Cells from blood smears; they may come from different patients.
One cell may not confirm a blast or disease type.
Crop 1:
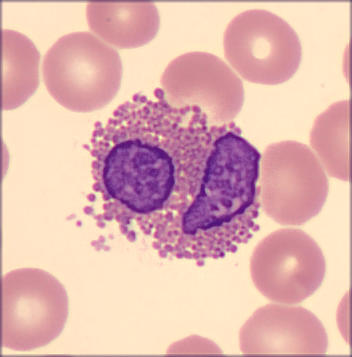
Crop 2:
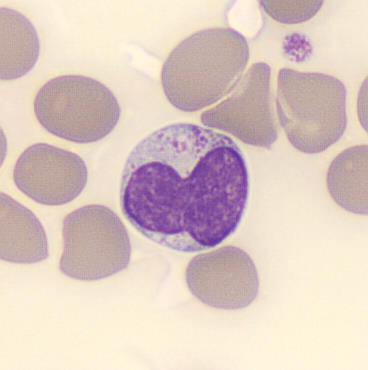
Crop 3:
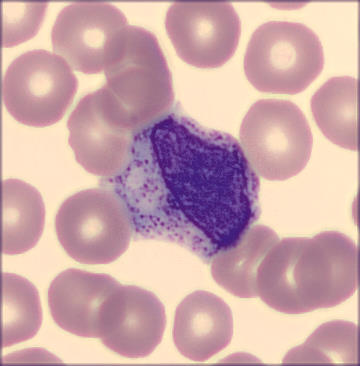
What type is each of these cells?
Crop 1: eosinophil
Crop 2: large granular lymphocyte
Crop 3: myelocyte